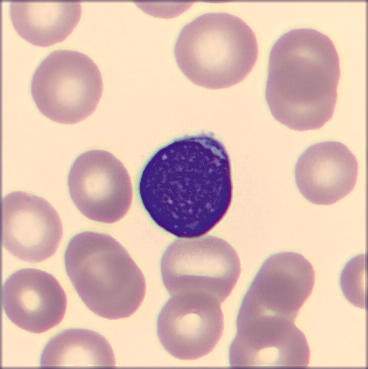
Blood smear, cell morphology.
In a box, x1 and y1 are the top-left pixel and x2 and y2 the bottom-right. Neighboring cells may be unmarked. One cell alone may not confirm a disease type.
Lymphoblast: x1=136 y1=130 x2=234 y2=238